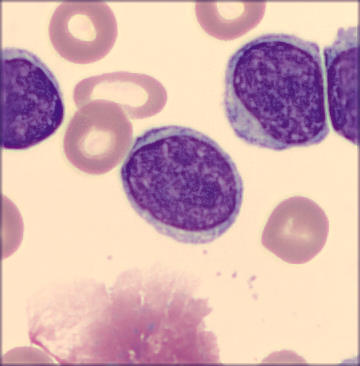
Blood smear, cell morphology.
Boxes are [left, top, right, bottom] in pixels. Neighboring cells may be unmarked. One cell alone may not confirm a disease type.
[15, 287, 226, 366]: lysed cell
[119, 122, 245, 247]: chronic lymphocytic leukemia cell
[221, 30, 328, 153]: chronic lymphocytic leukemia cell
3 cells are marked: chronic lymphocytic leukemia cell (2) and lysed cell (1).